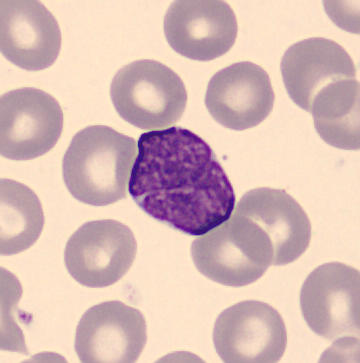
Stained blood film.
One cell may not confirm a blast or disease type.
Cell type: follicular lymphoma cell.